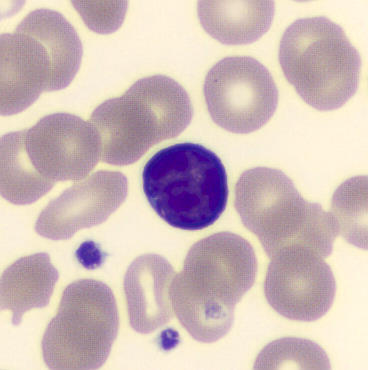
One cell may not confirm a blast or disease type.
Microscope photo of a blood film.
Chronic lymphocytic leukemia cell.